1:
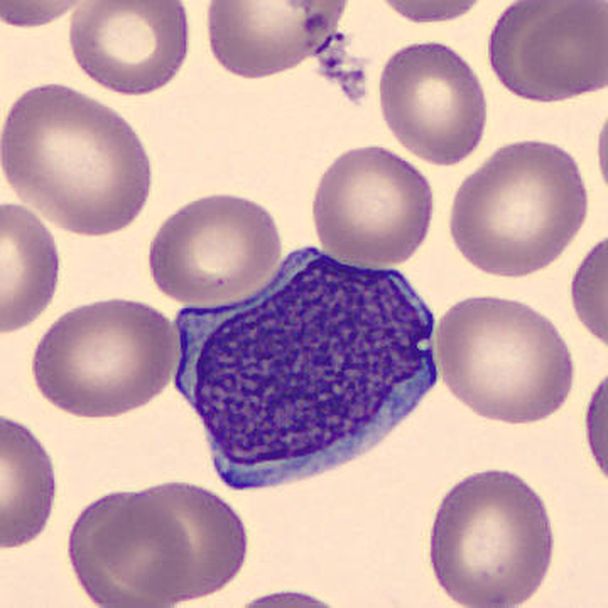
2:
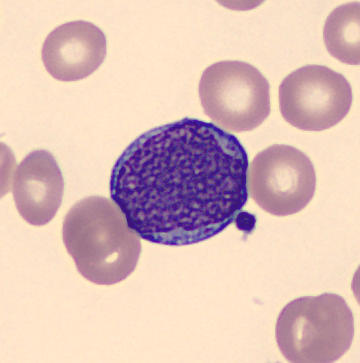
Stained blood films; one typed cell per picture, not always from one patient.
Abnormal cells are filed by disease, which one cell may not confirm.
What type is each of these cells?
1: myeloblast
2: lymphoblast